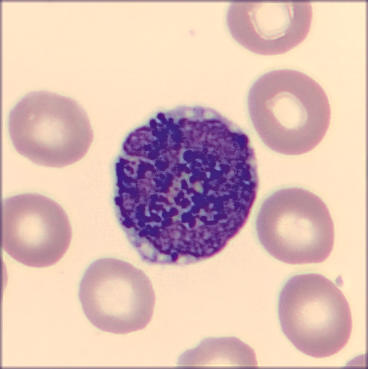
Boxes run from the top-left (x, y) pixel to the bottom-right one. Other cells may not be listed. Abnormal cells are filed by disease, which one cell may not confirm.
Blood smear, cell morphology.
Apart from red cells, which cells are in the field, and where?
Basophil: (109, 103) to (260, 267)